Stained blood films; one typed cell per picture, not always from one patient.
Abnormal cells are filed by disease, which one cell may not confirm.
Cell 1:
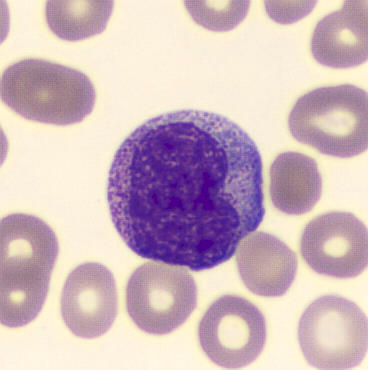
Promyelocyte.
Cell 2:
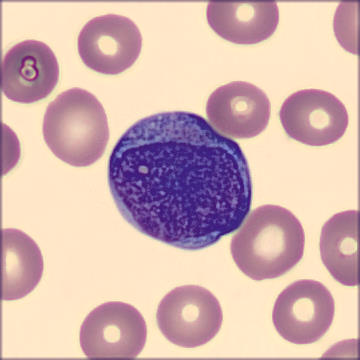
Acute promyelocytic leukemia (AML-M3) cell.
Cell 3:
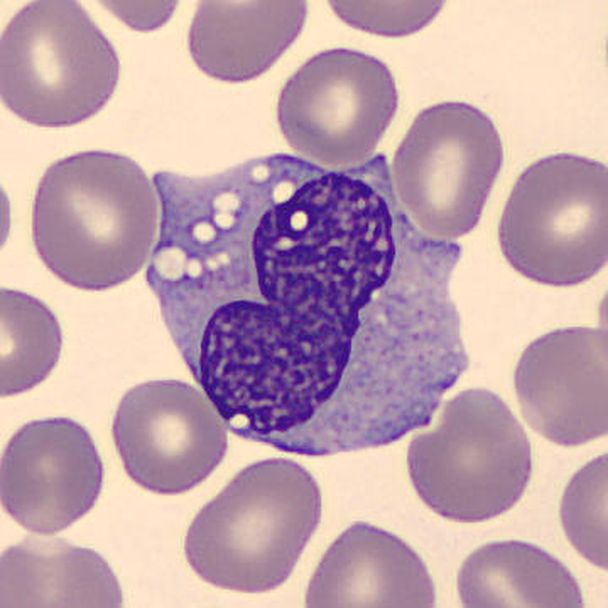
Monocyte.